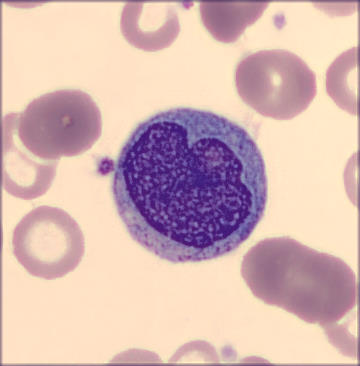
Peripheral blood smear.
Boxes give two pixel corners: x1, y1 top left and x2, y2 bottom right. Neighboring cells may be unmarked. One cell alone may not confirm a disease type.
Monocyte: x1=111 y1=104 x2=269 y2=266